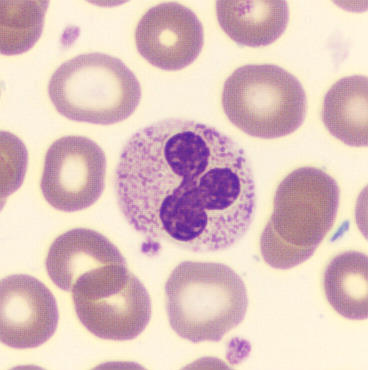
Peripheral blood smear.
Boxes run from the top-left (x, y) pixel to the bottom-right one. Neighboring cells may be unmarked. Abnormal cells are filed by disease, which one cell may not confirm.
(113, 115) to (258, 256): neutrophil